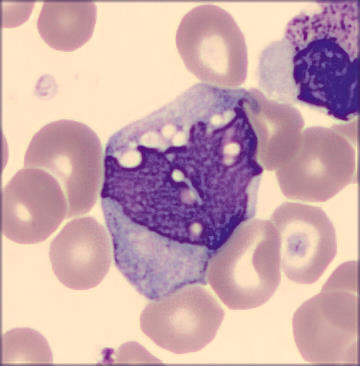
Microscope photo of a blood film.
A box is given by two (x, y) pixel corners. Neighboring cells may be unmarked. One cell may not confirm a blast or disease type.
(97, 82)-(263, 302): monocyte